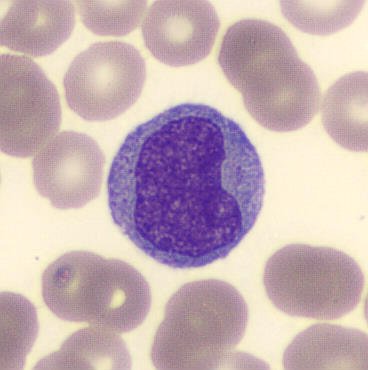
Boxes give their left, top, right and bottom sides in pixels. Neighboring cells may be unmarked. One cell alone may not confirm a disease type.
Blood smear, cell morphology.
Hyperbasophilic/activated lymphocyte: left=105, top=102, right=267, bottom=271